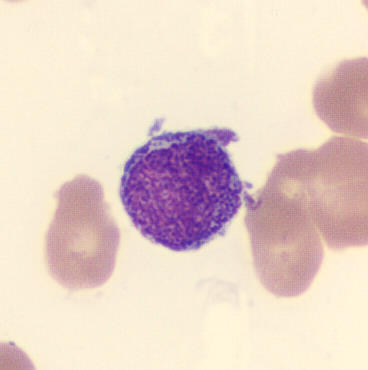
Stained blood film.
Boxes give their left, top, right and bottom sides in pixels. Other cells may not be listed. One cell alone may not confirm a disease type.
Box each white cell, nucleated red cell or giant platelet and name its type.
Acute promyelocytic leukemia (AML-M3) cell: left=116, top=124, right=244, bottom=254